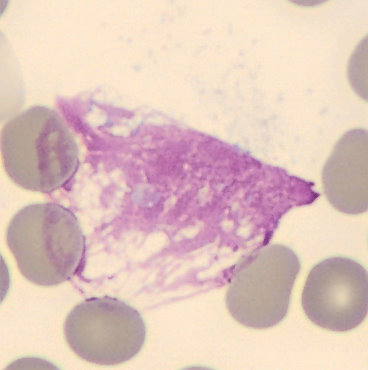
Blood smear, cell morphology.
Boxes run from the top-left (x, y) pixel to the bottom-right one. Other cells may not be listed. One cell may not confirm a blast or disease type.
(36, 92) to (317, 314): lysed cell